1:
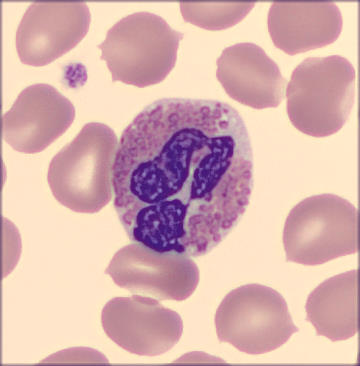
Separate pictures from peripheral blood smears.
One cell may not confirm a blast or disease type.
Eosinophil.
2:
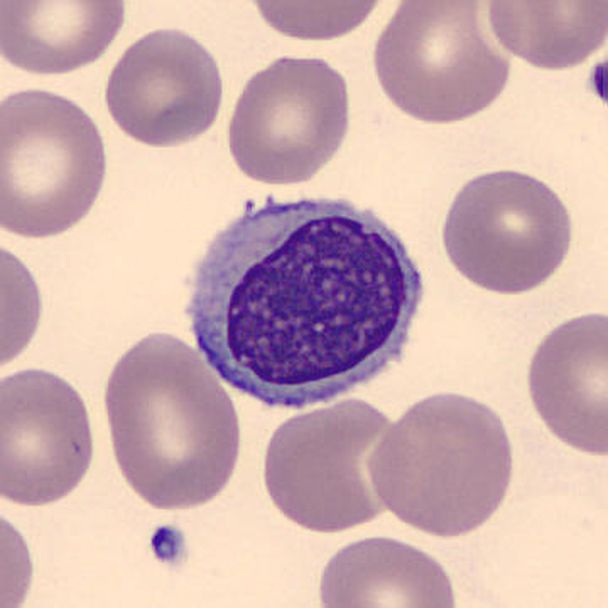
Marginal zone lymphoma cell.
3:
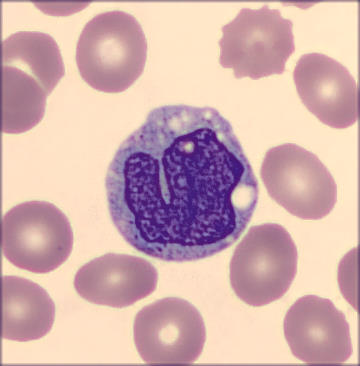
Monocyte.
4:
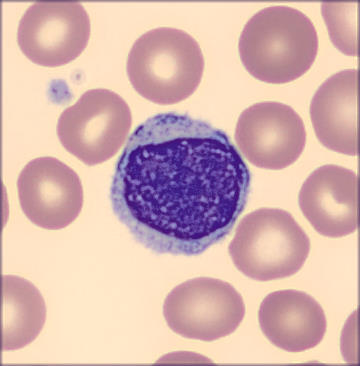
Marginal zone lymphoma cell.